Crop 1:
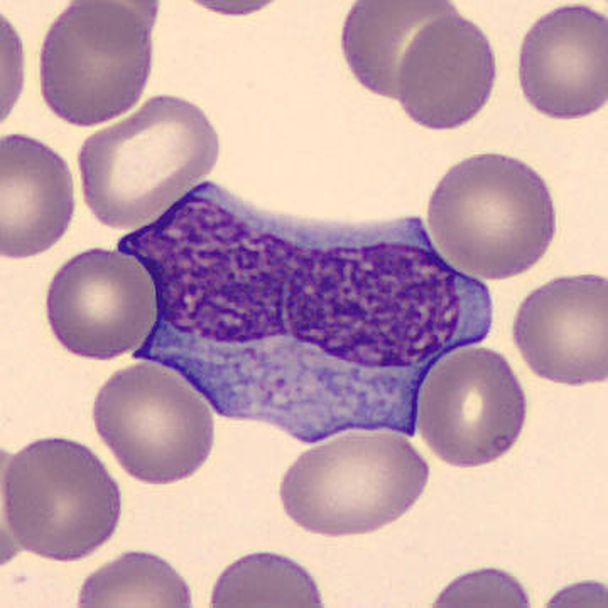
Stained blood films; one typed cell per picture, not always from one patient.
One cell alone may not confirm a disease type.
Hyperbasophilic/activated lymphocyte.
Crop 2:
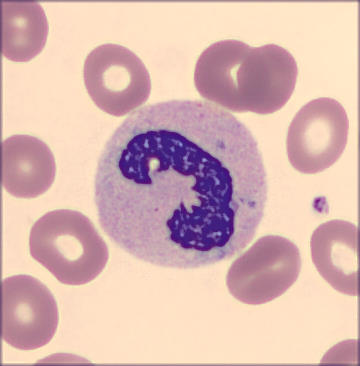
Neutrophil.
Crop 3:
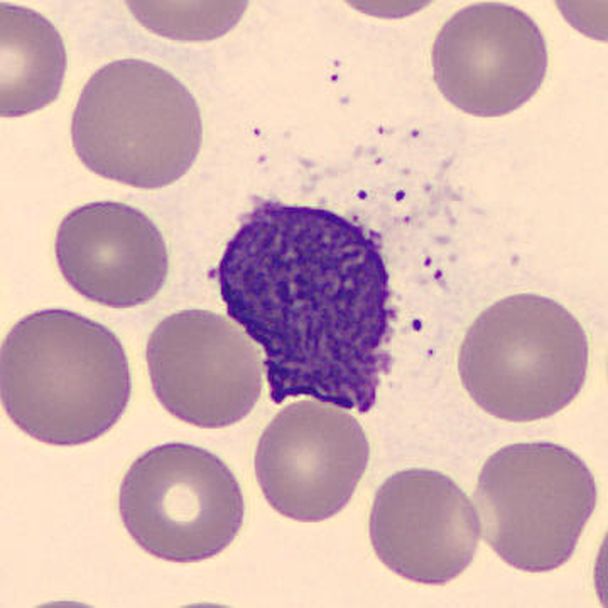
Lysed cell.
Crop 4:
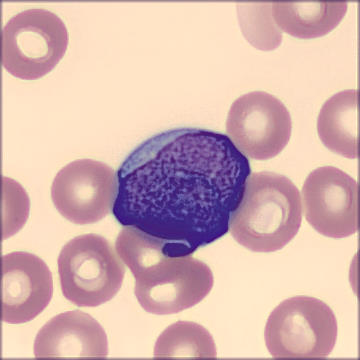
Undifferentiated blast.